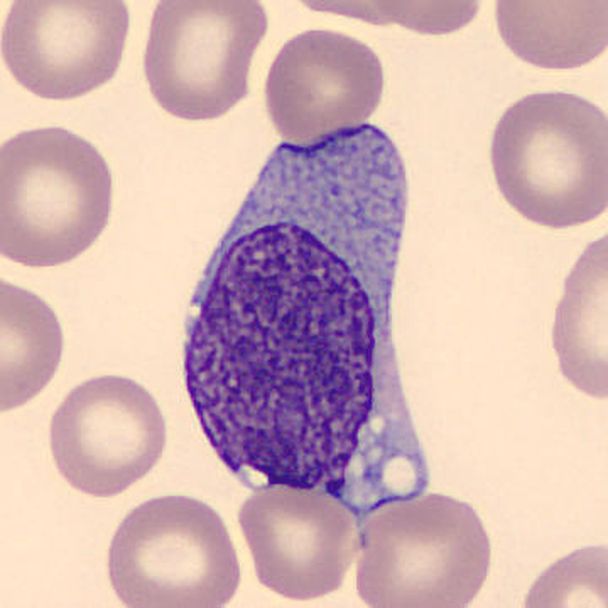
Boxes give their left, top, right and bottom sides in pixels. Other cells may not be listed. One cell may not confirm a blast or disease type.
Blood smear, cell morphology.
Myeloblast: left=177, top=115, right=427, bottom=516